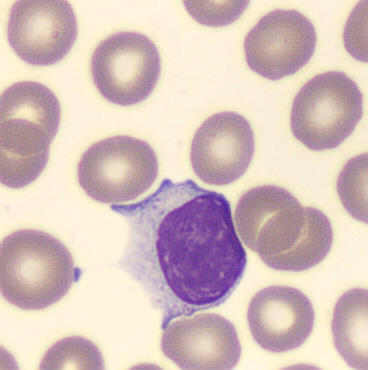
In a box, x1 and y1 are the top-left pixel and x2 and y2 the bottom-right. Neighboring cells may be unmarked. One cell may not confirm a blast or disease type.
Peripheral blood smear.
Large granular lymphocyte: x1=115 y1=174 x2=250 y2=325